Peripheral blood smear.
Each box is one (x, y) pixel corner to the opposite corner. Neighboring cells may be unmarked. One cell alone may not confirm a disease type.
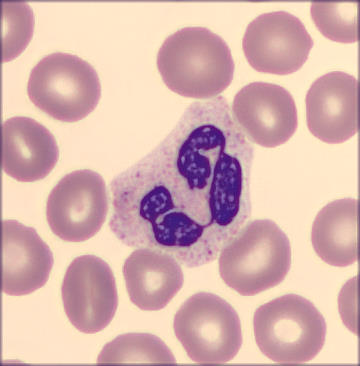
(110, 98) to (254, 269): neutrophil